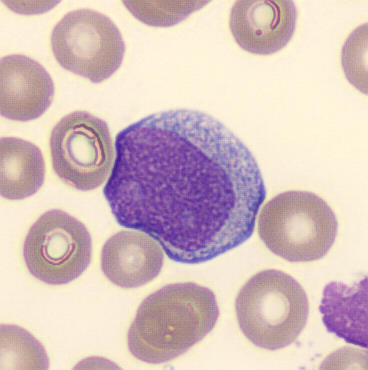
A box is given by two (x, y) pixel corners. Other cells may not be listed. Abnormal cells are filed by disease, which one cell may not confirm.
Peripheral blood smear.
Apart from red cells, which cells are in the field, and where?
Monoblast: (101, 104)-(269, 267)
Lysed cell: (317, 266)-(368, 355)